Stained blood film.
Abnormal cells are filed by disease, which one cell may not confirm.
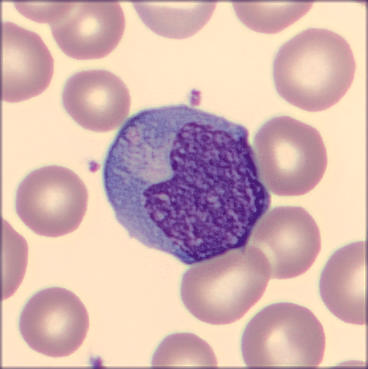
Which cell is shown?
This is a hyperbasophilic/activated lymphocyte.